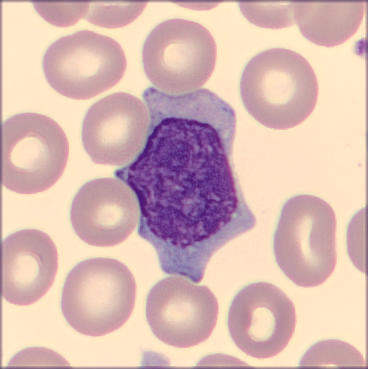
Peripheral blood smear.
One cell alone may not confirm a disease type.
The cell is a chronic lymphocytic leukemia cell.